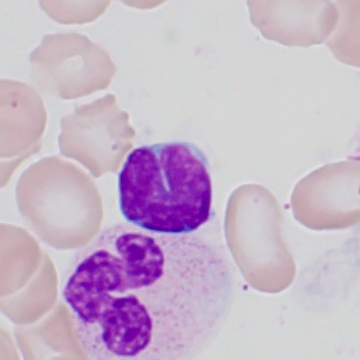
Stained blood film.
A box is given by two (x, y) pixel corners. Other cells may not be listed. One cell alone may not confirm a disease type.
Neutrophil: (47, 223)-(220, 358)
Follicular lymphoma cell: (117, 134)-(218, 236)